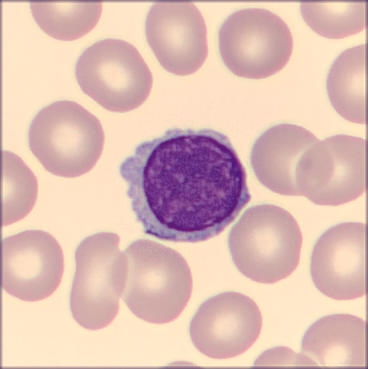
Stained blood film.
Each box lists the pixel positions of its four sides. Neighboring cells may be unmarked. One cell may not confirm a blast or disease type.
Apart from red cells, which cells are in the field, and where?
Lymphocyte: left=120, top=126, right=249, bottom=244